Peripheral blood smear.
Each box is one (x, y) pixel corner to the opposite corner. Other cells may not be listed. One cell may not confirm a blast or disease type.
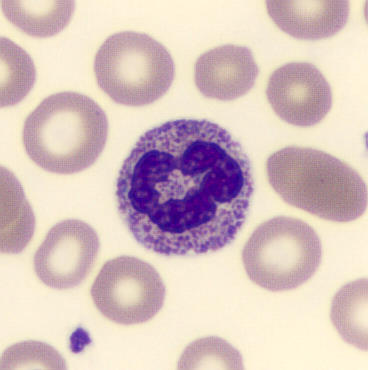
Neutrophil: (112, 115) to (257, 261)